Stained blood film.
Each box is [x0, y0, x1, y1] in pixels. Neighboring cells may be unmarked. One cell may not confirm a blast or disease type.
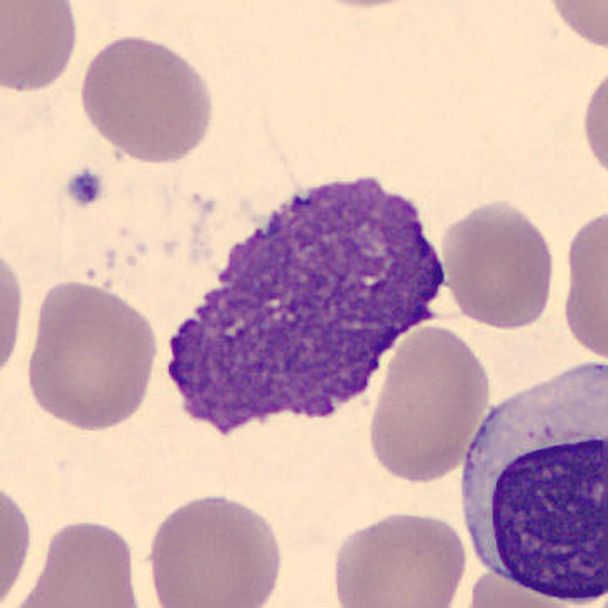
[168, 178, 445, 428]: lysed cell